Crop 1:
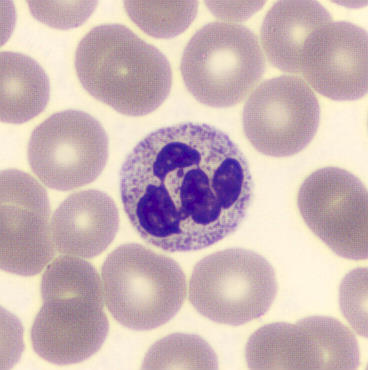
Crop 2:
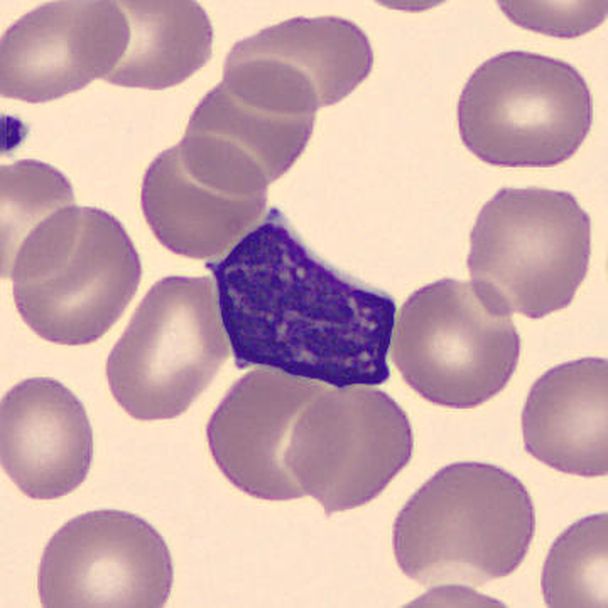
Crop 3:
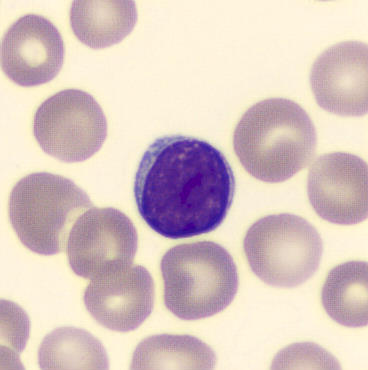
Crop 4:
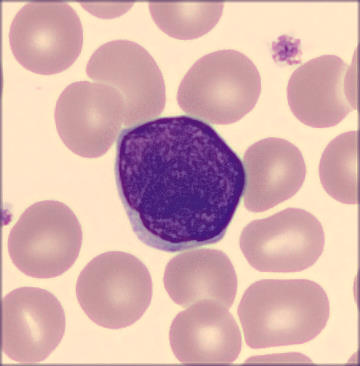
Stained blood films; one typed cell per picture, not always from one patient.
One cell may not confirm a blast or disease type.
Crop 1: neutrophil
Crop 2: chronic lymphocytic leukemia cell
Crop 3: marginal zone lymphoma cell
Crop 4: Sézary cell